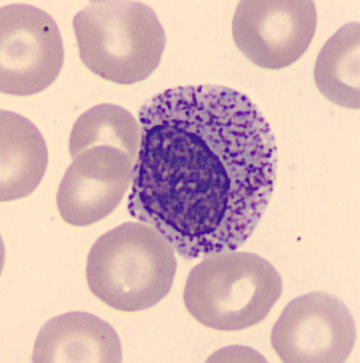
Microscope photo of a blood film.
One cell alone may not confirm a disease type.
Myelocyte.